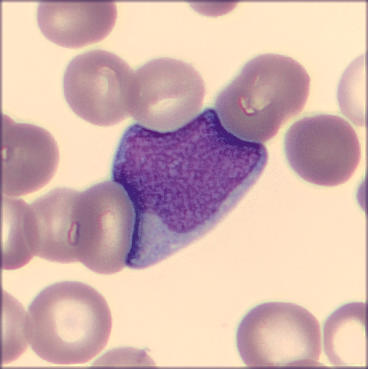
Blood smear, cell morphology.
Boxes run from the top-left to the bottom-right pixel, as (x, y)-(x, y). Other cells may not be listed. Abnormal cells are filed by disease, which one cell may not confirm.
(108, 108)-(270, 270): undifferentiated blast